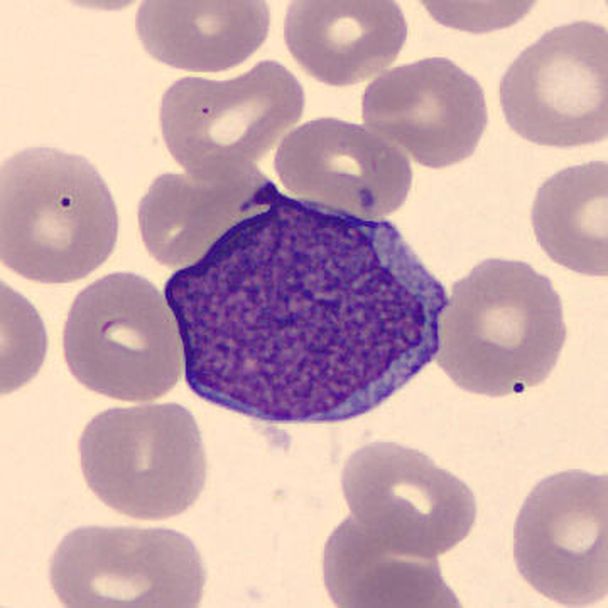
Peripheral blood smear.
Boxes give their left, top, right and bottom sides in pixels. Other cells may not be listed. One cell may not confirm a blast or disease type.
Myeloblast: left=167, top=185, right=446, bottom=429